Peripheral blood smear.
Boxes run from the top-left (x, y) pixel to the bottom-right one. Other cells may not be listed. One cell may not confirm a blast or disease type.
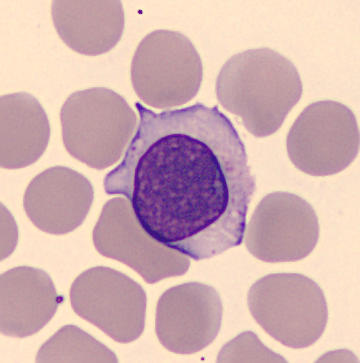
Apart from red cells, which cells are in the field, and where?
Hyperbasophilic/activated lymphocyte: (97, 101) to (254, 275)